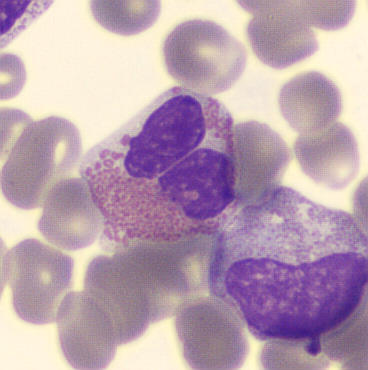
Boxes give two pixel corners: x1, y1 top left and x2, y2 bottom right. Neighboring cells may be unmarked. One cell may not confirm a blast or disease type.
Stained blood film.
Eosinophil: x1=81 y1=87 x2=236 y2=265
Myelocyte: x1=213 y1=179 x2=349 y2=348